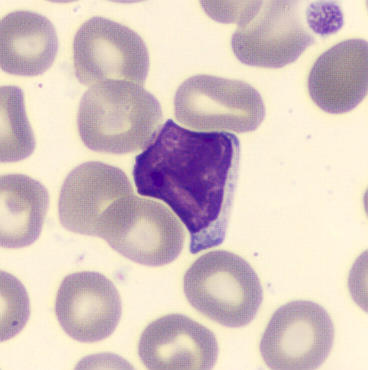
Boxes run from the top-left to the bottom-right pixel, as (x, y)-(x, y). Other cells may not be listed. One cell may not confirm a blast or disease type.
Blood smear, cell morphology.
(130, 118)-(244, 253): chronic lymphocytic leukemia cell